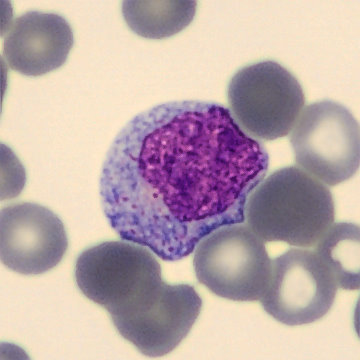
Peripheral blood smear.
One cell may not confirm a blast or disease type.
Classified as a promyelocyte.